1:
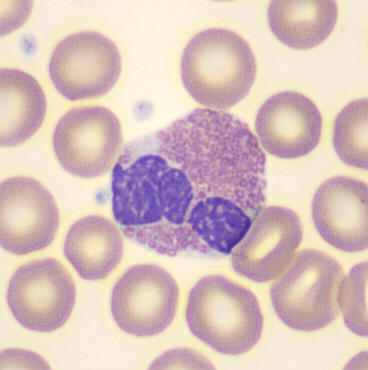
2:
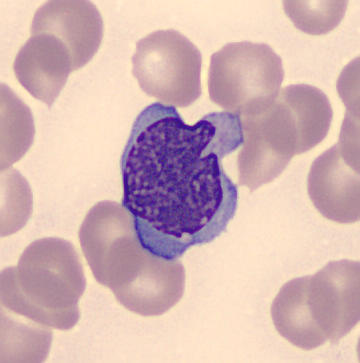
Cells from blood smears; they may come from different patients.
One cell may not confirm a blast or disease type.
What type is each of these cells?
1: eosinophil
2: hyperbasophilic/activated lymphocyte